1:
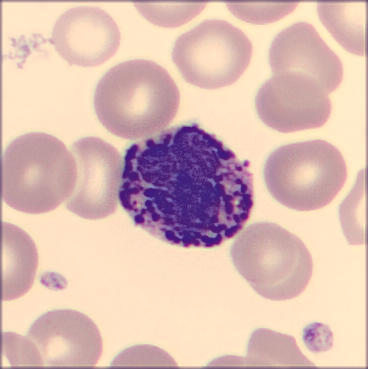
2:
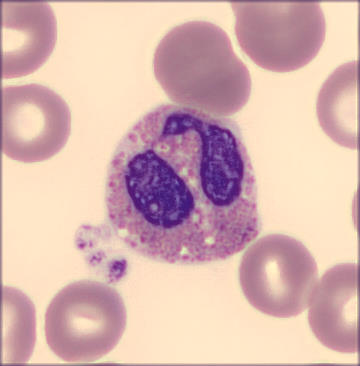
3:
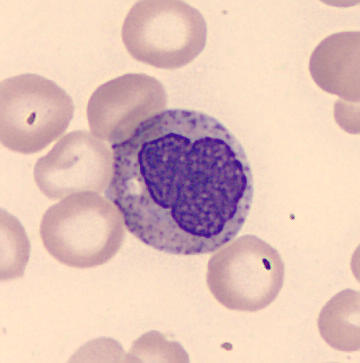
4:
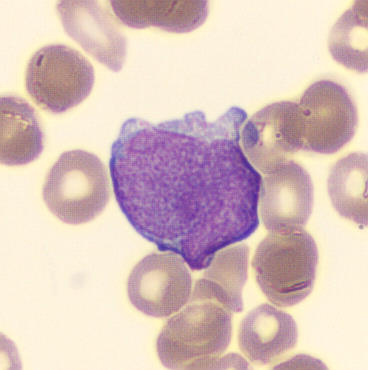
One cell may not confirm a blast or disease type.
Separate pictures from peripheral blood smears.
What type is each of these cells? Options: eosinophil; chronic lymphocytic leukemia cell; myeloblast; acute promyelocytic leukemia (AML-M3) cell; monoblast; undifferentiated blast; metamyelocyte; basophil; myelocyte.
1: basophil
2: eosinophil
3: metamyelocyte
4: acute promyelocytic leukemia (AML-M3) cell